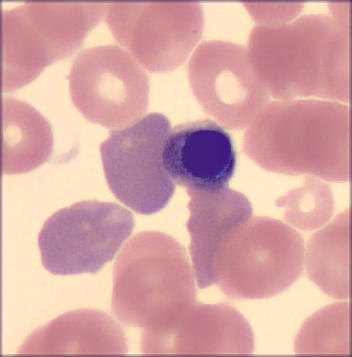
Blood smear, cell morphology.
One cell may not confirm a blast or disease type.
The cell is an erythroblast.